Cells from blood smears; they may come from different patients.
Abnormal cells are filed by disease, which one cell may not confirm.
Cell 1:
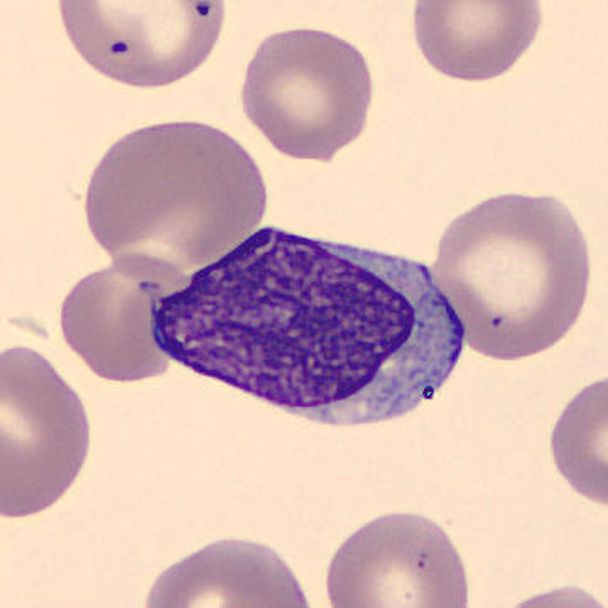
Myeloblast.
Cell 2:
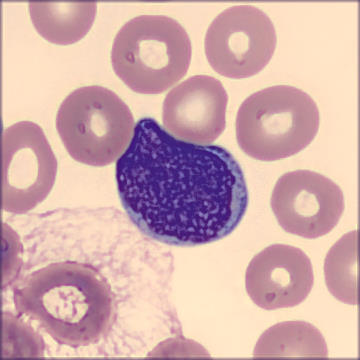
Undifferentiated blast.
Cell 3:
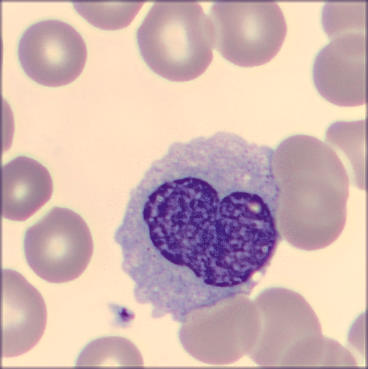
Monocyte.
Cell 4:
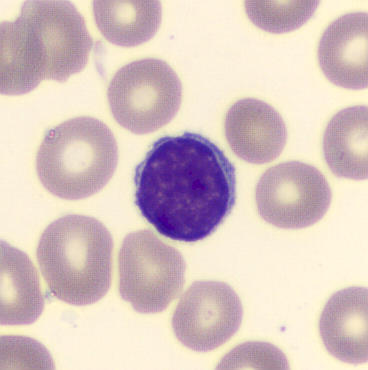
Chronic lymphocytic leukemia cell.
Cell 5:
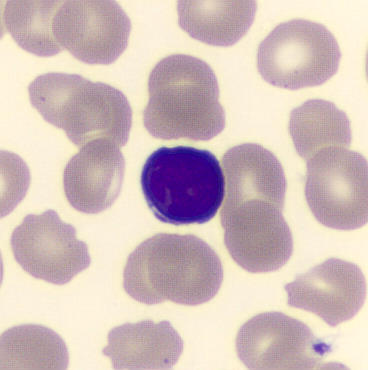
Chronic lymphocytic leukemia cell.
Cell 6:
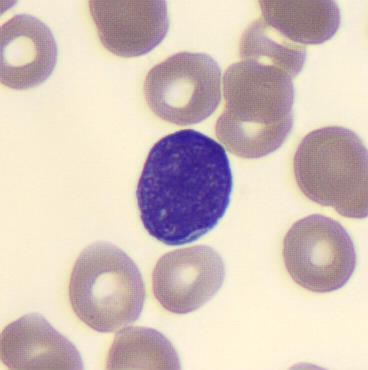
Undifferentiated blast.